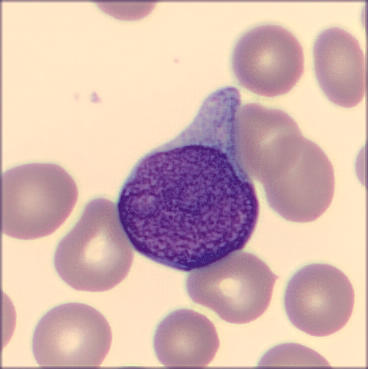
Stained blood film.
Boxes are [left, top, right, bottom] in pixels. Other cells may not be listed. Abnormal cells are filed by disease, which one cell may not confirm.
Undifferentiated blast: [115, 75, 259, 264]